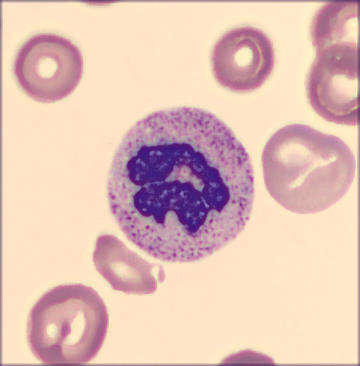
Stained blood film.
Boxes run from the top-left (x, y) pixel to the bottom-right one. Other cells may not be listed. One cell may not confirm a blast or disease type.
(105, 105) to (255, 265): neutrophil